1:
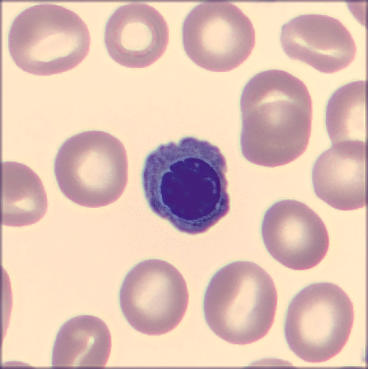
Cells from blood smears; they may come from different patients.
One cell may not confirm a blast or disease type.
Erythroblast.
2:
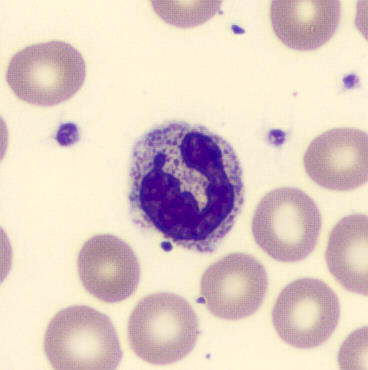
Neutrophil.